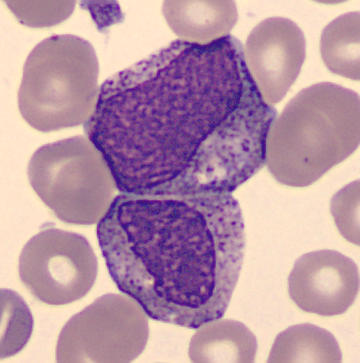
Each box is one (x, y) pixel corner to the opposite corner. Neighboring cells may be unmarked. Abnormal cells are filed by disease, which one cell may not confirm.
Microscope photo of a blood film.
Promyelocyte: (84, 33) to (272, 201)
Myelocyte: (100, 176) to (251, 329)